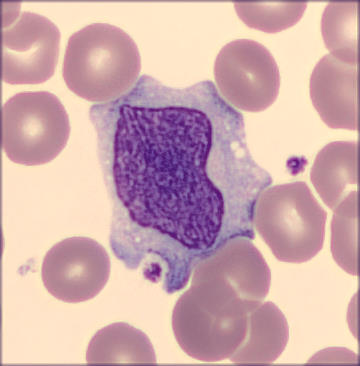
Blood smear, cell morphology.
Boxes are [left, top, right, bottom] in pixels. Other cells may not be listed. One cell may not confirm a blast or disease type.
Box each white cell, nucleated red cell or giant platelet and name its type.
Monocyte: [91, 70, 270, 289]